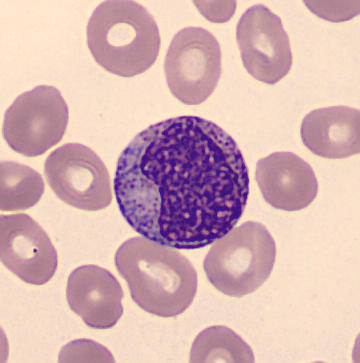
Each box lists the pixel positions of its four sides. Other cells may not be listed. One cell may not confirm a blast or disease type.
Blood smear, cell morphology.
left=110, top=114, right=251, bottom=252: myelocyte